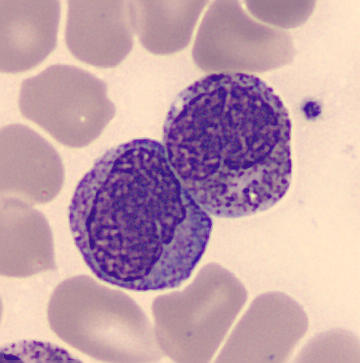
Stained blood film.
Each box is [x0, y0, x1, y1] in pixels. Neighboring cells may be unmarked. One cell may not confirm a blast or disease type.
[64, 137, 212, 291]: promyelocyte
[161, 69, 295, 221]: promyelocyte